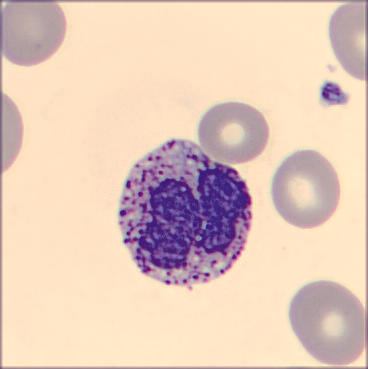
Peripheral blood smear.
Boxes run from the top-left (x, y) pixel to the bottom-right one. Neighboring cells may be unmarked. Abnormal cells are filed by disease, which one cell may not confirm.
(113, 137) to (253, 290): basophil